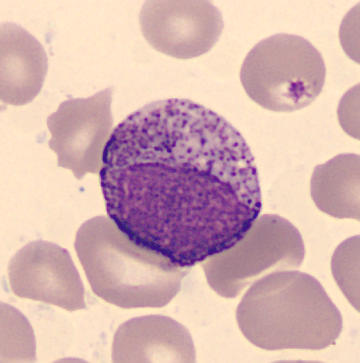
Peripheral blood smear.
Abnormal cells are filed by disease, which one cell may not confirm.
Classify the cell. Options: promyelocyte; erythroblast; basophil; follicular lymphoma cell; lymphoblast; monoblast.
This is a promyelocyte.